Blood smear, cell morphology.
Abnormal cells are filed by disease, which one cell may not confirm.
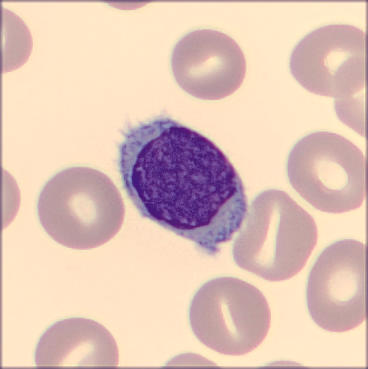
Marginal zone lymphoma cell.